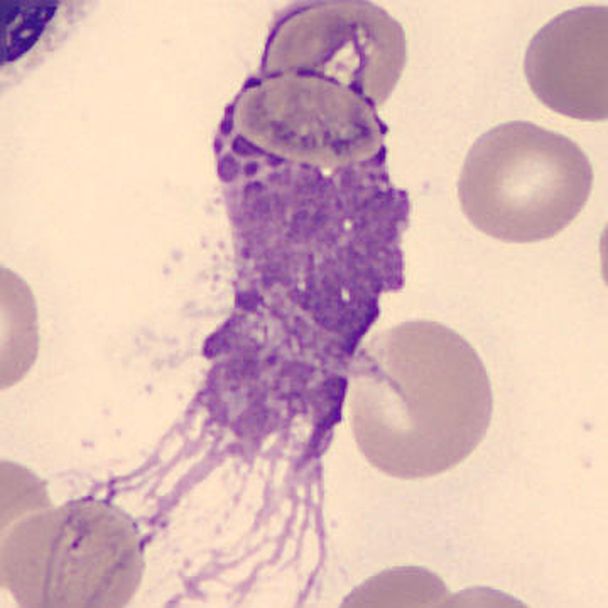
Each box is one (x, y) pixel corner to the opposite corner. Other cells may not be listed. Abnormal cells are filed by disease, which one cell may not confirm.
Stained blood film.
Lysed cell: (208, 78) to (403, 424)